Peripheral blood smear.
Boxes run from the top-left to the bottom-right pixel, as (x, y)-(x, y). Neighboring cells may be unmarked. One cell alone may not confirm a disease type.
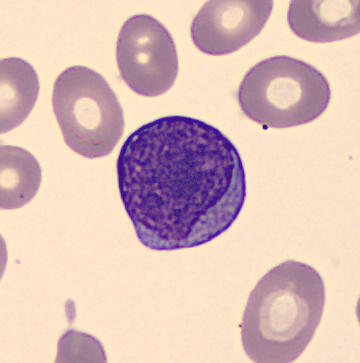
(112, 114)-(248, 253): myeloblast